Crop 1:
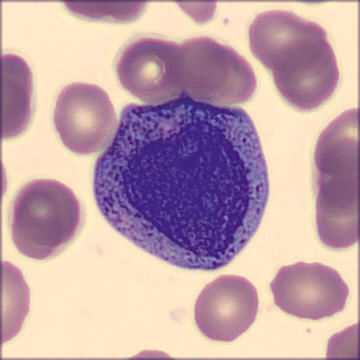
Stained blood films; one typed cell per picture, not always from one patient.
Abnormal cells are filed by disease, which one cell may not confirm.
Acute promyelocytic leukemia (AML-M3) cell.
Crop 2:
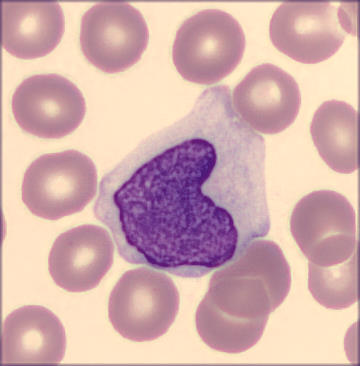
Monocyte.